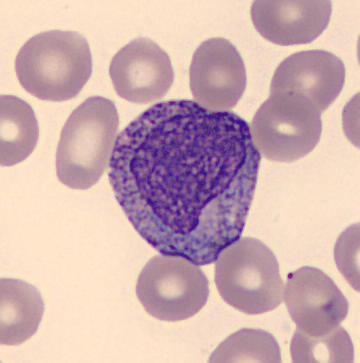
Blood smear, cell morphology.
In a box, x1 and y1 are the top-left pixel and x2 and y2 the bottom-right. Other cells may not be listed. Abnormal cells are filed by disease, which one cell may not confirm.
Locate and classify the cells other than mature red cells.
Promyelocyte: x1=106 y1=97 x2=262 y2=267